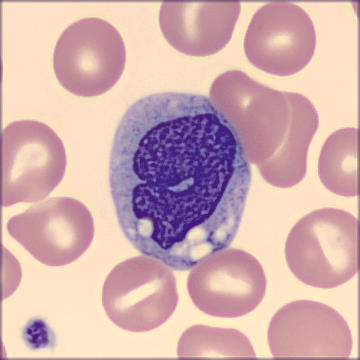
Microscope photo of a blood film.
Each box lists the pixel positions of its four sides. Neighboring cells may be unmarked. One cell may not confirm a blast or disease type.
left=105, top=89, right=252, bottom=271: monocyte